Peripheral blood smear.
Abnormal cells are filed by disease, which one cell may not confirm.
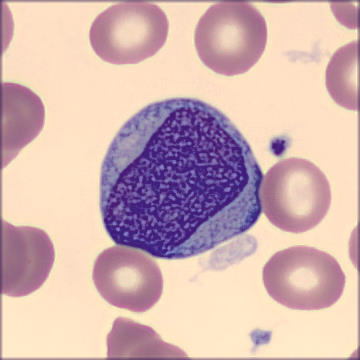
This is a myeloblast.